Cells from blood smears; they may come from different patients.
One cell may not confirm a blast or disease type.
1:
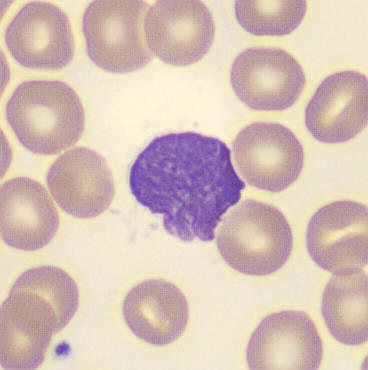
Lysed cell.
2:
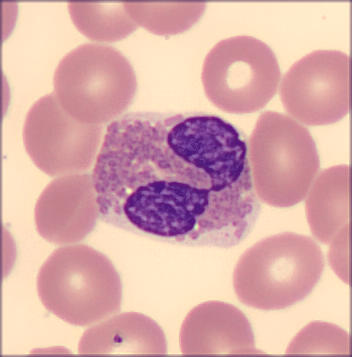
Eosinophil.
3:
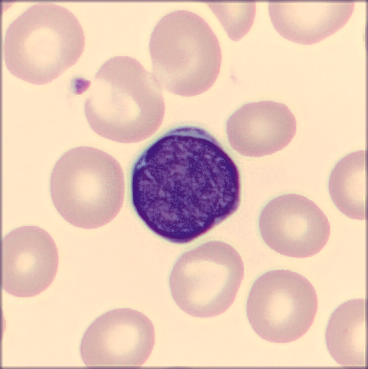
Sézary cell.